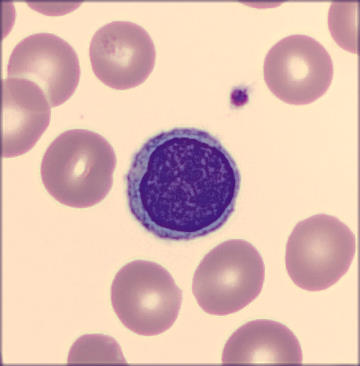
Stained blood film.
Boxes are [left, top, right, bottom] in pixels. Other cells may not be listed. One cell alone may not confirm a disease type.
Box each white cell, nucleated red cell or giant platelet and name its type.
Lymphocyte: [124, 124, 241, 242]